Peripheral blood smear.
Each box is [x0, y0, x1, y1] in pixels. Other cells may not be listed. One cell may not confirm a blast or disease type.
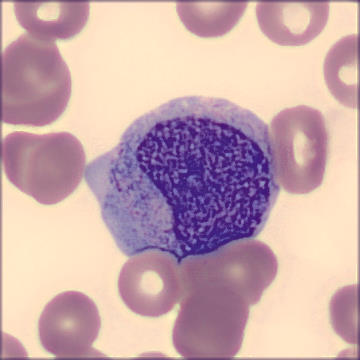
[87, 93, 283, 263]: acute promyelocytic leukemia (AML-M3) cell